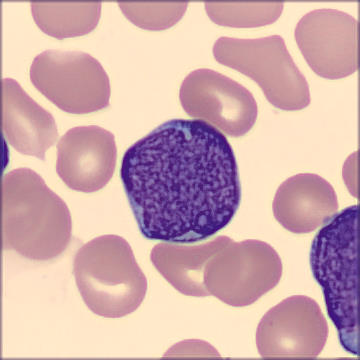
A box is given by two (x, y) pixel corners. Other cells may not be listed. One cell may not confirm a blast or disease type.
Peripheral blood smear.
(120, 116)-(243, 245): undifferentiated blast